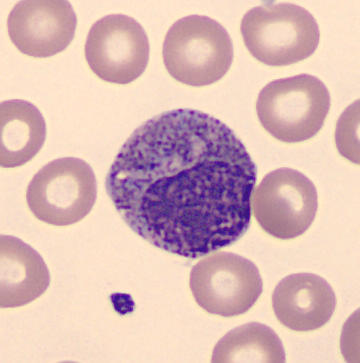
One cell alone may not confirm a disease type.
Blood smear, cell morphology.
The cell is a myelocyte.